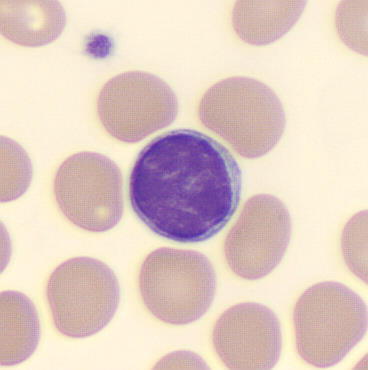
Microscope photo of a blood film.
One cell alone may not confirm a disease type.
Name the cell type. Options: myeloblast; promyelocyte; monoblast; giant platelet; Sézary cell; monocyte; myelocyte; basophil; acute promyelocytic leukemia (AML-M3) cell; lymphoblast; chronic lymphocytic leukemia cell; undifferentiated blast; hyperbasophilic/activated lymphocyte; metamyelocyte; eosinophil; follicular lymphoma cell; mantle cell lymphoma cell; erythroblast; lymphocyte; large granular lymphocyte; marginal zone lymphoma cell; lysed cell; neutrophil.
The cell is a chronic lymphocytic leukemia cell.